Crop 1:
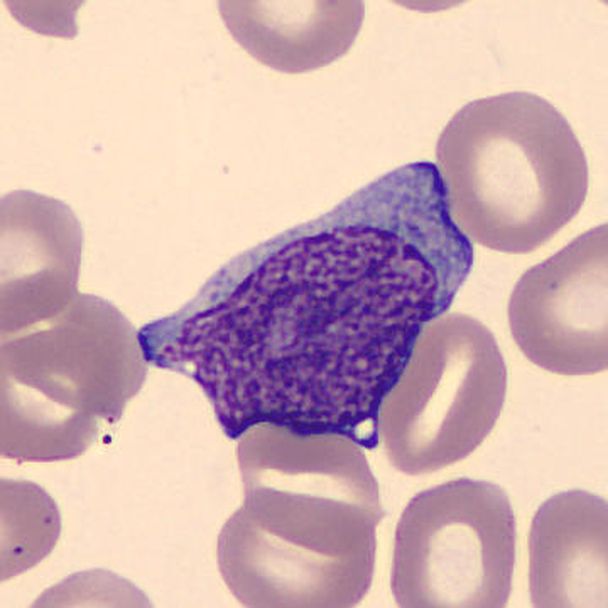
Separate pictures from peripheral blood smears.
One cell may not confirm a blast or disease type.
Myeloblast.
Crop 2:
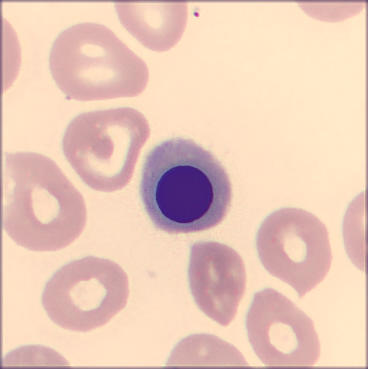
Erythroblast.
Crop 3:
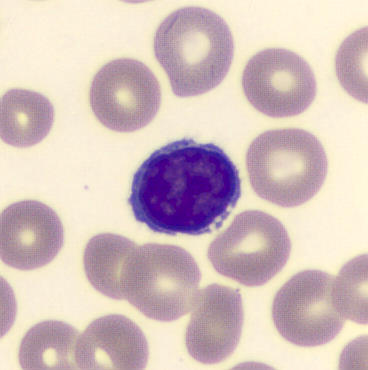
Lymphocyte.
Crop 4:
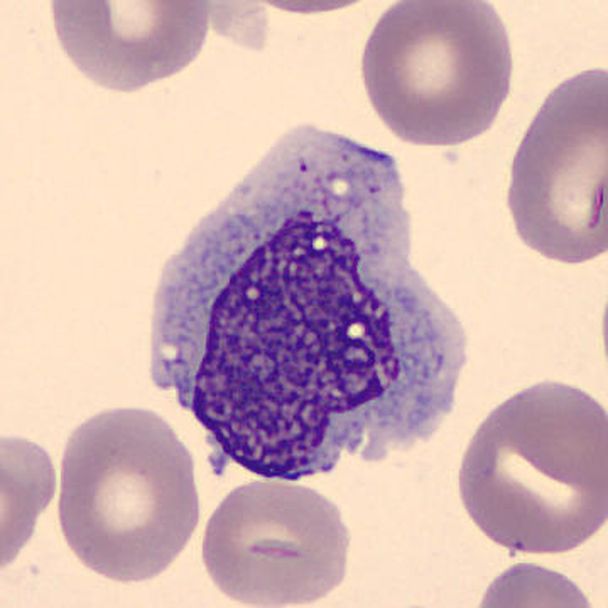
Monoblast.